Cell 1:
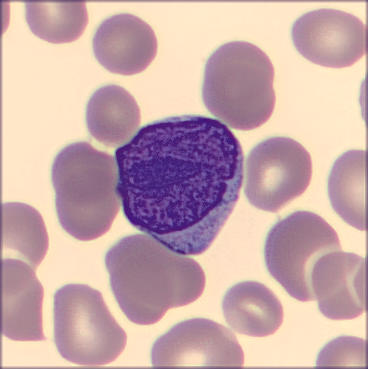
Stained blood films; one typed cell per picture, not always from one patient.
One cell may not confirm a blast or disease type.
Myeloblast.
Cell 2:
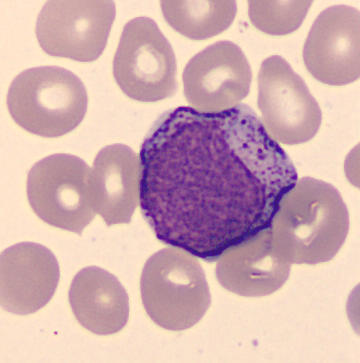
Myelocyte.